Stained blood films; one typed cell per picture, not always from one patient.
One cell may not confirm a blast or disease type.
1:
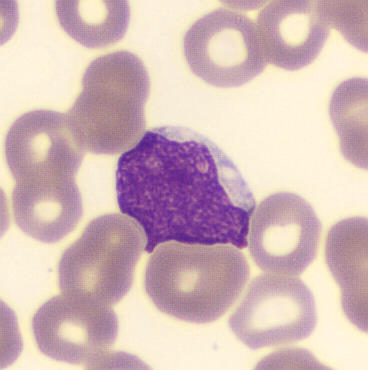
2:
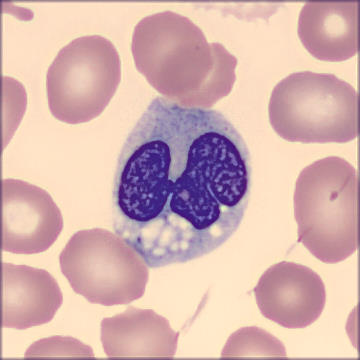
1: undifferentiated blast or myeloblast (labeled differently on repeated readings)
2: monocyte